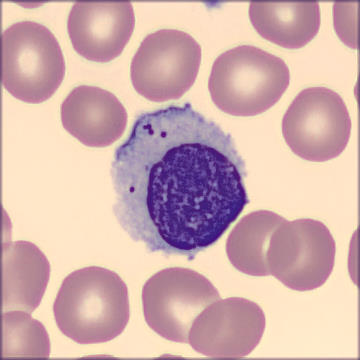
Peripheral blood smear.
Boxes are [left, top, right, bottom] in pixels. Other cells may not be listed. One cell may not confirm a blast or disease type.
[110, 102, 248, 255]: large granular lymphocyte